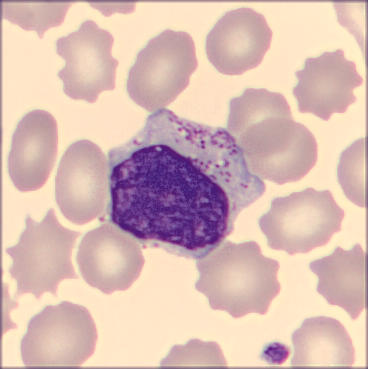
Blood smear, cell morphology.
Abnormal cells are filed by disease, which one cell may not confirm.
Large granular lymphocyte.